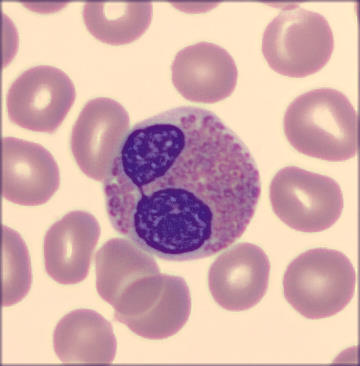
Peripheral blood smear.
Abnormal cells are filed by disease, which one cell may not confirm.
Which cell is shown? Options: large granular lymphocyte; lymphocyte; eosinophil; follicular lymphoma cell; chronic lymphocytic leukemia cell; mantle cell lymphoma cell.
This is an eosinophil.